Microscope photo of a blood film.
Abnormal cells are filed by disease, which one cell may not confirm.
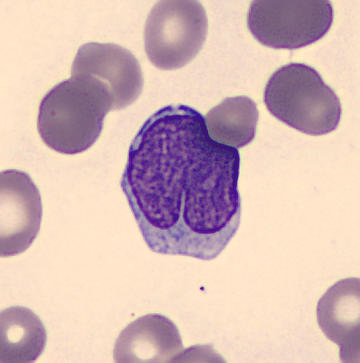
This is a lymphoblast.